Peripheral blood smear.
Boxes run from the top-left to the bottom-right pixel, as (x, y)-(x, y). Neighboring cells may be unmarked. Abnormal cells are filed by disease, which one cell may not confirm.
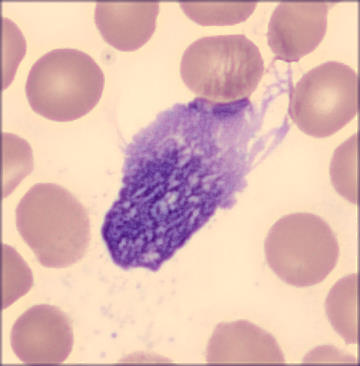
Lysed cell: (98, 99)-(252, 275)